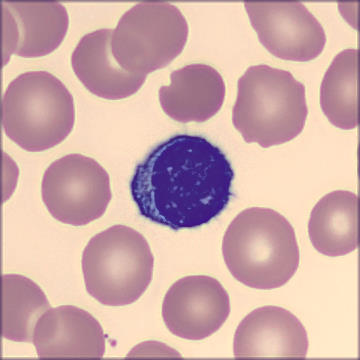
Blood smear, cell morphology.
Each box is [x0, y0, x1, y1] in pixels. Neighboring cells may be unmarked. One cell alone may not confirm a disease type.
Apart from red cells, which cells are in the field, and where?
Chronic lymphocytic leukemia cell: [128, 131, 236, 232]